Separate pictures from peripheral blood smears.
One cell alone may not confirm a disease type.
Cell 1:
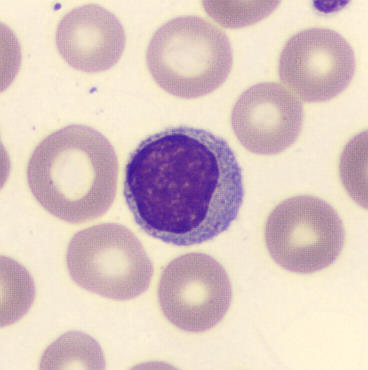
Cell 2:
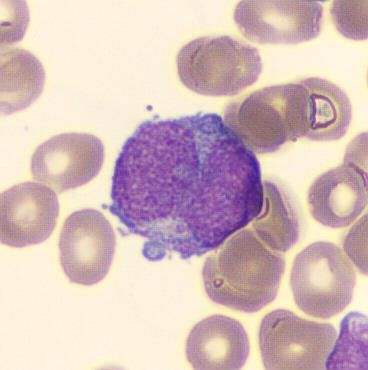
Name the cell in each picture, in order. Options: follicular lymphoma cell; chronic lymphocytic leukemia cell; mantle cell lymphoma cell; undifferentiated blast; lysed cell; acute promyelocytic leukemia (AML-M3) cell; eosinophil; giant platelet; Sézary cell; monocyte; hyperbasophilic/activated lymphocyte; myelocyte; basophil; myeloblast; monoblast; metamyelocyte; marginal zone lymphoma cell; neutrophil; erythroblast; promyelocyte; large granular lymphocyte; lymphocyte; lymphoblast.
Cell 1: lymphocyte
Cell 2: acute promyelocytic leukemia (AML-M3) cell